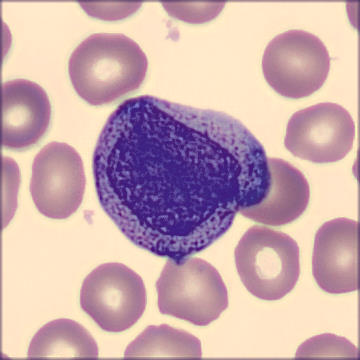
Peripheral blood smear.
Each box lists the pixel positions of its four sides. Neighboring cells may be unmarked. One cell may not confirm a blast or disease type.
Acute promyelocytic leukemia (AML-M3) cell: left=90, top=92, right=269, bottom=259